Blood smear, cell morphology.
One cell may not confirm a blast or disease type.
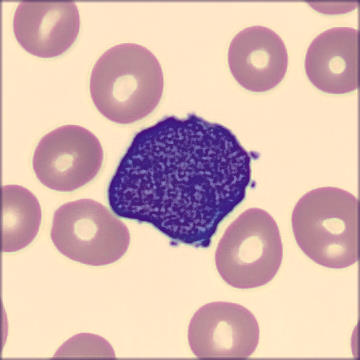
Classified as an acute promyelocytic leukemia (AML-M3) cell.